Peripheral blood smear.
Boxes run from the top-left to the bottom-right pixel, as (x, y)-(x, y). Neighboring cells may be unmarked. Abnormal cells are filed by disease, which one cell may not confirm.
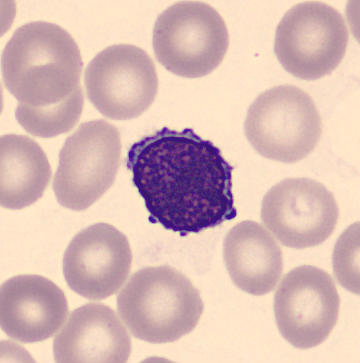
(126, 124)-(236, 235): Sézary cell